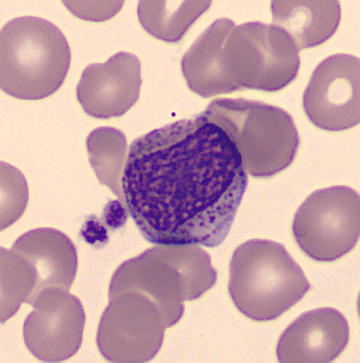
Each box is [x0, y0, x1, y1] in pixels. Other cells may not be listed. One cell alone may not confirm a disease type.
Blood smear, cell morphology.
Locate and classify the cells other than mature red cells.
Myelocyte: [120, 114, 249, 248]